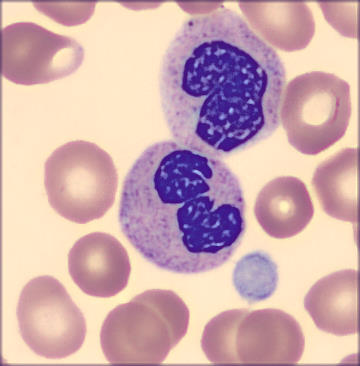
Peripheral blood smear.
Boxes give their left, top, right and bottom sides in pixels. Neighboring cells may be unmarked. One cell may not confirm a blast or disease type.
left=117, top=138, right=247, bottom=277: neutrophil
left=157, top=8, right=286, bottom=156: neutrophil